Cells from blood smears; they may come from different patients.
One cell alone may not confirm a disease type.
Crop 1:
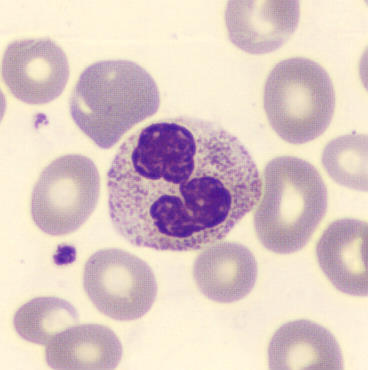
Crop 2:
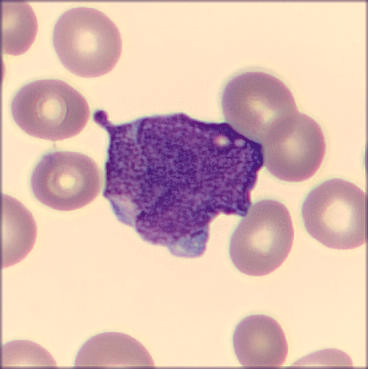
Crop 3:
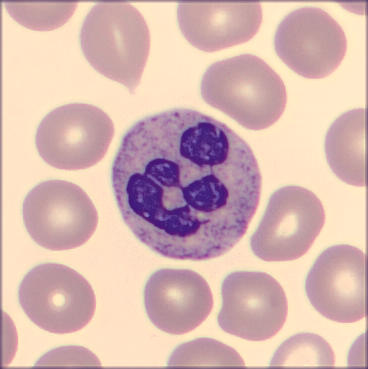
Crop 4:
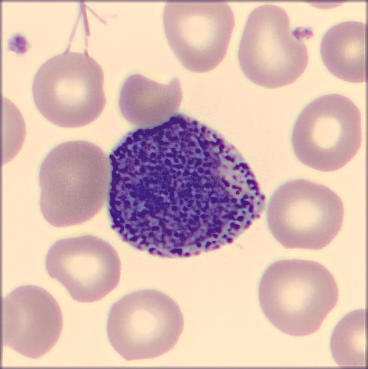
Crop 1: neutrophil
Crop 2: acute promyelocytic leukemia (AML-M3) cell
Crop 3: neutrophil
Crop 4: myelocyte